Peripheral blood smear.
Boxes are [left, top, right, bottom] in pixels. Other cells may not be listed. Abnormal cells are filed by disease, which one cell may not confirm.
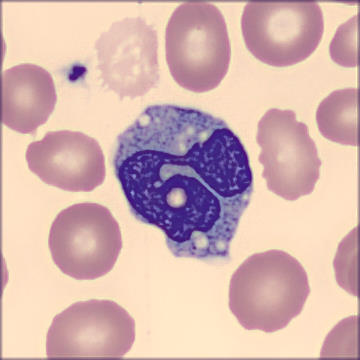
Monocyte: [112, 102, 255, 263]